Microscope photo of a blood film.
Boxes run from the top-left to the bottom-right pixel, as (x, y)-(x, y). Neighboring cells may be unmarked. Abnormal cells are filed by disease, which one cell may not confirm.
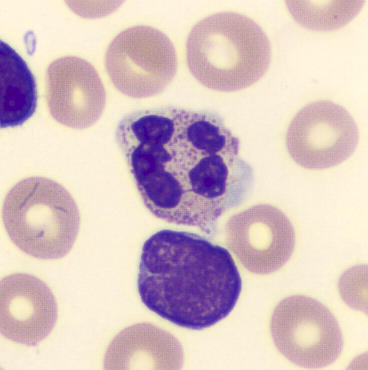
Neutrophil: (115, 103)-(252, 230)
Lymphocyte: (133, 226)-(242, 331)